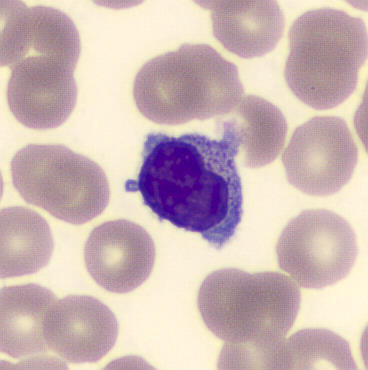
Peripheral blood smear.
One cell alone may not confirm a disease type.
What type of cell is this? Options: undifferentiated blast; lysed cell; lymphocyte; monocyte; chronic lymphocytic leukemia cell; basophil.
Lymphocyte.